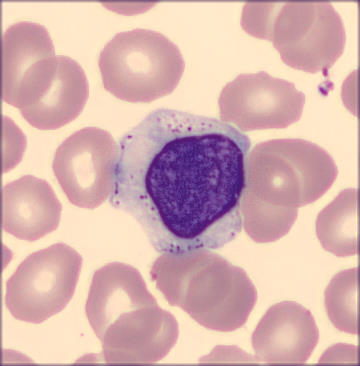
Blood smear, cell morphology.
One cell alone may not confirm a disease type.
Cell type: large granular lymphocyte.